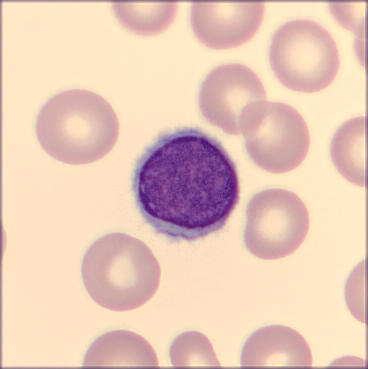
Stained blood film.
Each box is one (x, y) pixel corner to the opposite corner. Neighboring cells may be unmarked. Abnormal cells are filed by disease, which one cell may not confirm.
Marginal zone lymphoma cell: (130, 124) to (240, 242)